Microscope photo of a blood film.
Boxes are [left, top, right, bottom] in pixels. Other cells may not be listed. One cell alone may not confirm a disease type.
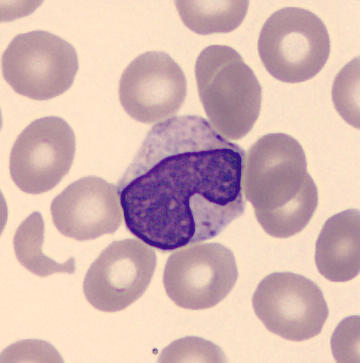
Metamyelocyte: [116, 114, 248, 254]